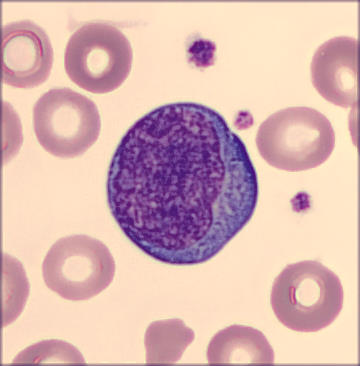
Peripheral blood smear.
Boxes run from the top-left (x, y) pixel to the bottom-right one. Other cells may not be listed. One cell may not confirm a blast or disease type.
Hyperbasophilic/activated lymphocyte: (103, 100) to (258, 267)